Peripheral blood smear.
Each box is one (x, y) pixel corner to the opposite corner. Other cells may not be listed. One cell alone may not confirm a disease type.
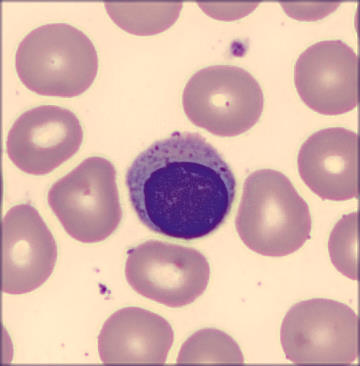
Large granular lymphocyte: (125, 132) to (236, 239)